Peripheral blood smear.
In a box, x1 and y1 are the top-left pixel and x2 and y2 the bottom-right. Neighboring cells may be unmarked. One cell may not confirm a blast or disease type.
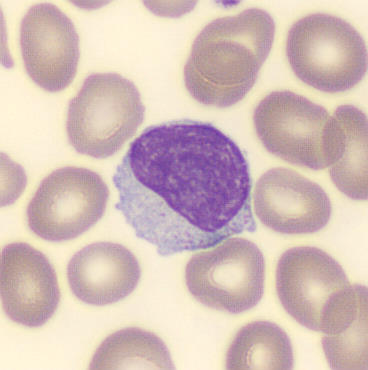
Large granular lymphocyte: x1=111 y1=116 x2=254 y2=259